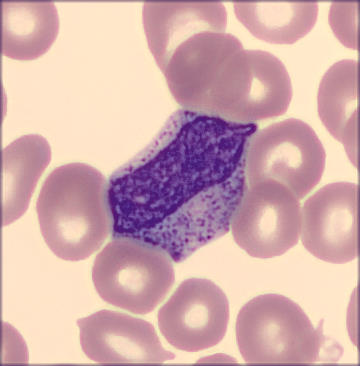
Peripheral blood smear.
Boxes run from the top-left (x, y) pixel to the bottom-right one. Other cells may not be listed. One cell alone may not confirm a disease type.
(102, 108) to (254, 263): metamyelocyte